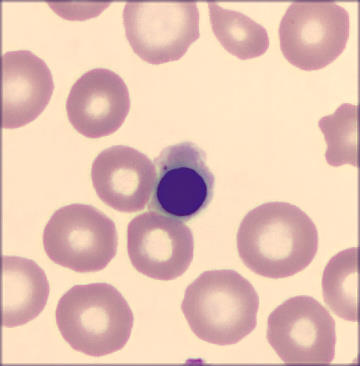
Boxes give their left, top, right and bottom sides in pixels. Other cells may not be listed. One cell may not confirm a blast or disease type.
Peripheral blood smear.
left=152, top=142, right=216, bottom=219: erythroblast